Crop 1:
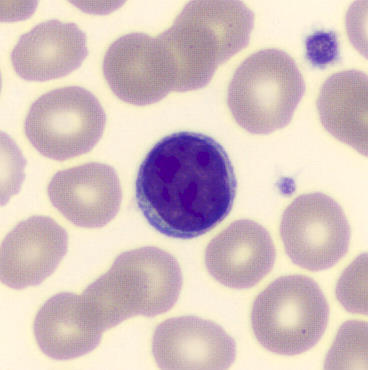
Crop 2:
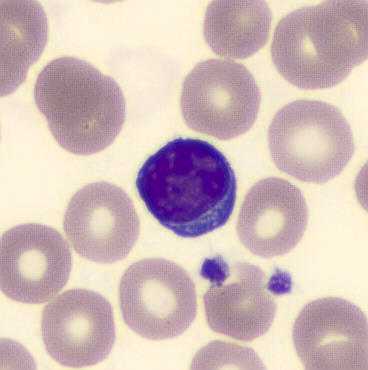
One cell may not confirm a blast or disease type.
Cells from blood smears; they may come from different patients.
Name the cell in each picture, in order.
Crop 1: chronic lymphocytic leukemia cell
Crop 2: lymphocyte